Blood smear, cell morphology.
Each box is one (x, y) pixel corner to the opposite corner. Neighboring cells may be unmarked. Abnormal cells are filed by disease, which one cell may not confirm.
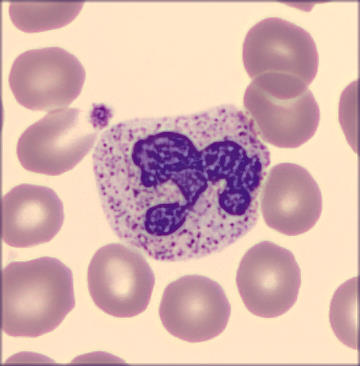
(90, 106) to (265, 264): neutrophil